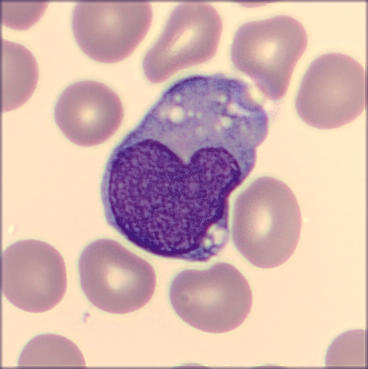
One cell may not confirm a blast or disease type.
Peripheral blood smear.
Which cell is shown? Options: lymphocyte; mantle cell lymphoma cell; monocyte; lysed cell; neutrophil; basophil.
This is a monocyte.